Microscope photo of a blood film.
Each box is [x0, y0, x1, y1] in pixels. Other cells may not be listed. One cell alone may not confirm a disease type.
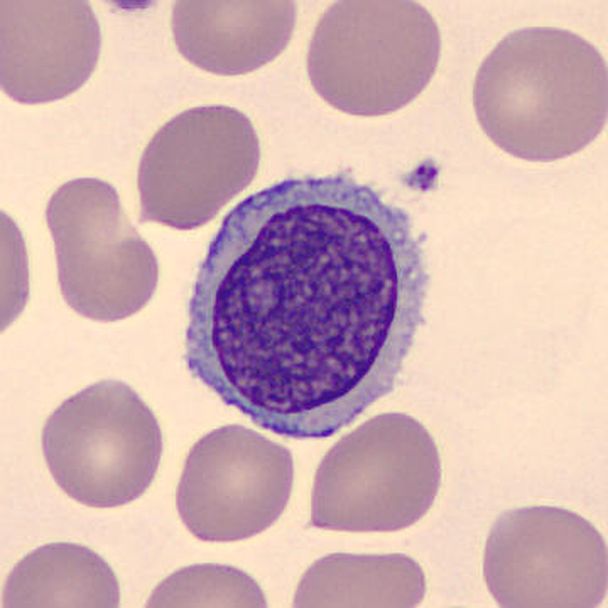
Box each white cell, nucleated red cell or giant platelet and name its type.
Marginal zone lymphoma cell: [184, 173, 430, 441]